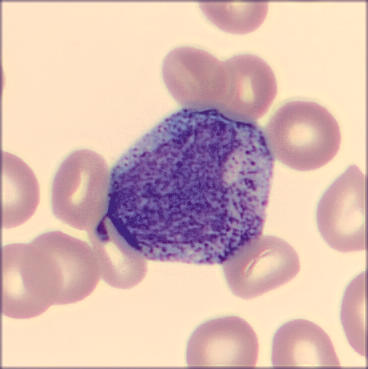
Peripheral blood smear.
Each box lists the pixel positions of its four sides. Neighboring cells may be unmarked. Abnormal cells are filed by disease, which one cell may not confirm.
left=101, top=103, right=276, bottom=267: promyelocyte